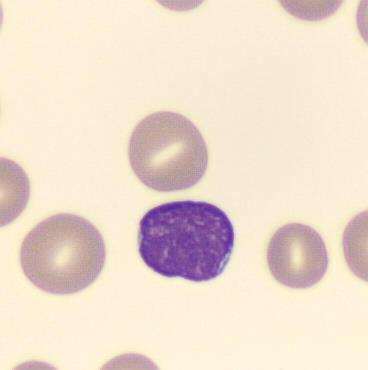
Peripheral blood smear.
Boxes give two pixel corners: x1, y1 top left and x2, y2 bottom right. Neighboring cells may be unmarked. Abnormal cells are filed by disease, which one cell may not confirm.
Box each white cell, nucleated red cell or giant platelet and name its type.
Follicular lymphoma cell: x1=135 y1=195 x2=237 y2=284